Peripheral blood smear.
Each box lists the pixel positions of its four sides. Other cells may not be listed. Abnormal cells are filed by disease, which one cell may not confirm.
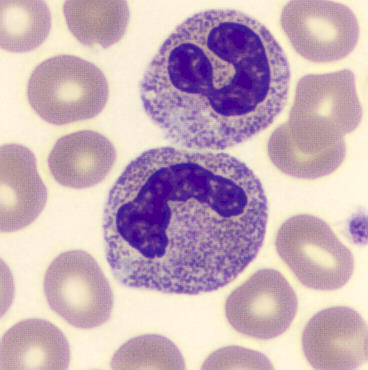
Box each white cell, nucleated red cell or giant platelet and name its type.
Neutrophil: left=99, top=140, right=271, bottom=297
Neutrophil: left=137, top=6, right=291, bottom=153